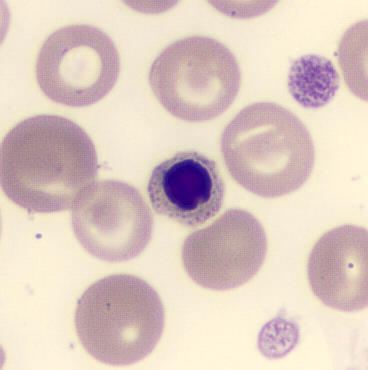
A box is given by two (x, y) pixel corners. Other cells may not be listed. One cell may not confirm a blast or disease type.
Stained blood film.
Erythroblast: (146, 148)-(227, 226)